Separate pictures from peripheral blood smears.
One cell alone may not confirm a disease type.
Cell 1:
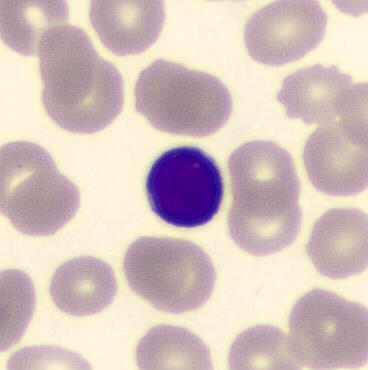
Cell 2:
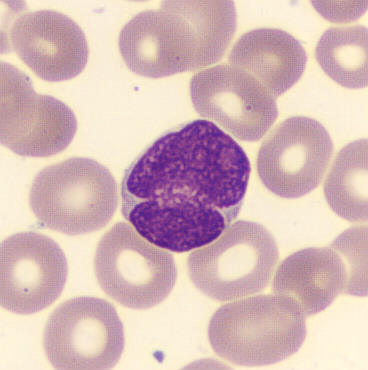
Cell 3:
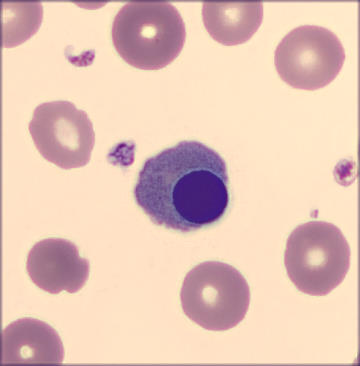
Cell 1: chronic lymphocytic leukemia cell
Cell 2: myeloblast or monoblast (labeled differently on repeated readings)
Cell 3: erythroblast